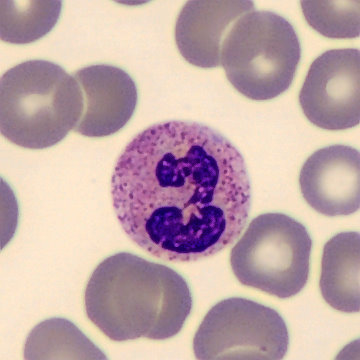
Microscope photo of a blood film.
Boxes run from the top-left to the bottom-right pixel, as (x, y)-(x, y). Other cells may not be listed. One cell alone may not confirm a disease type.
(108, 117)-(253, 264): neutrophil